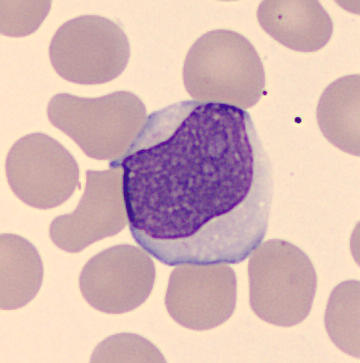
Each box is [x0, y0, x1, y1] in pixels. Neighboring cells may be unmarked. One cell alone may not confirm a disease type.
Blood smear, cell morphology.
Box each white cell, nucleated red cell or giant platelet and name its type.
Monocyte: [121, 99, 273, 267]